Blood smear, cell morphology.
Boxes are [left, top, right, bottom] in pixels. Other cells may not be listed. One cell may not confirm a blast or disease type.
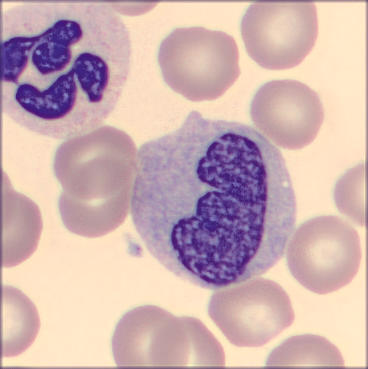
Neutrophil: [0, 0, 89, 101]
Monocyte: [129, 112, 297, 290]